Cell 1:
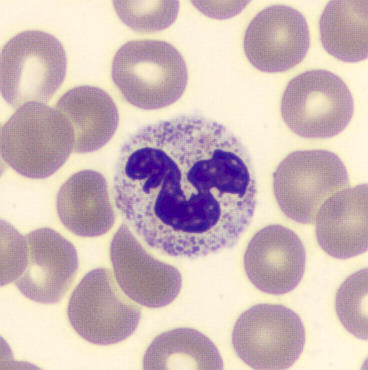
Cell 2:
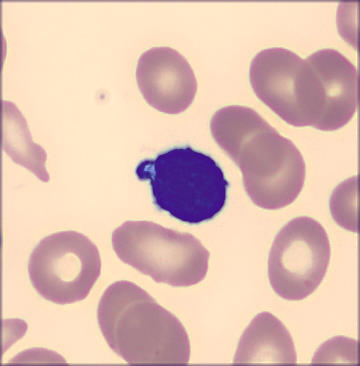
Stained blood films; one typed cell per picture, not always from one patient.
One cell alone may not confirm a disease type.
Cell 1: neutrophil
Cell 2: lymphocyte